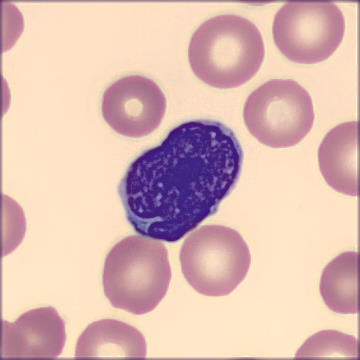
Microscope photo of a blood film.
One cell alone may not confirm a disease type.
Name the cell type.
Undifferentiated blast.